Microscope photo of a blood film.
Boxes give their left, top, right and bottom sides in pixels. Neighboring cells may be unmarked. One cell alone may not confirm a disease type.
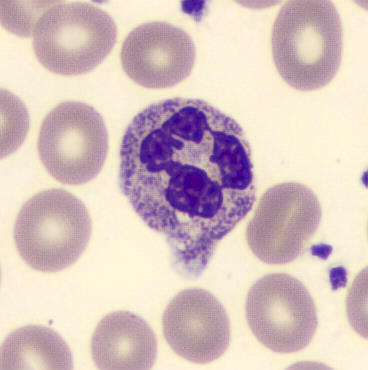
Neutrophil: left=115, top=95, right=258, bottom=279